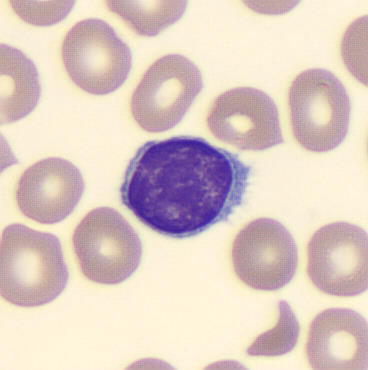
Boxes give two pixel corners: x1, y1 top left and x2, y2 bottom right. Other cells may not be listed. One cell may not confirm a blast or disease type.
Blood smear, cell morphology.
Chronic lymphocytic leukemia cell: x1=117 y1=133 x2=253 y2=241